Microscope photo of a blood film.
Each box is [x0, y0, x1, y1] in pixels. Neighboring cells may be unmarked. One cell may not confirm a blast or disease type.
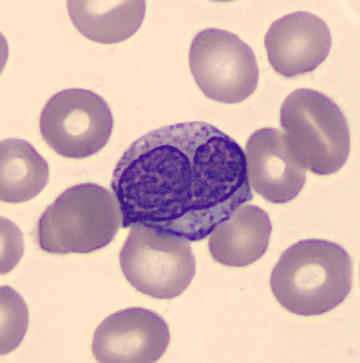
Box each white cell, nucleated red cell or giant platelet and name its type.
Metamyelocyte: [110, 118, 252, 242]